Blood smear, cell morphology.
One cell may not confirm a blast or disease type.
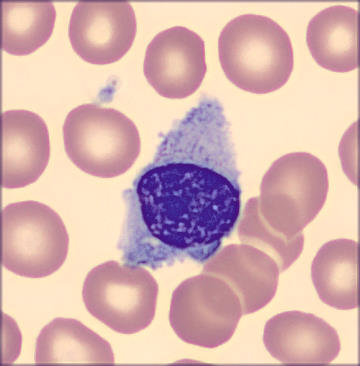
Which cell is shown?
This is a marginal zone lymphoma cell.